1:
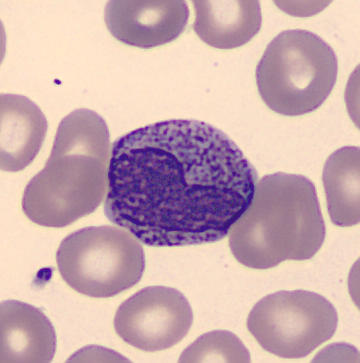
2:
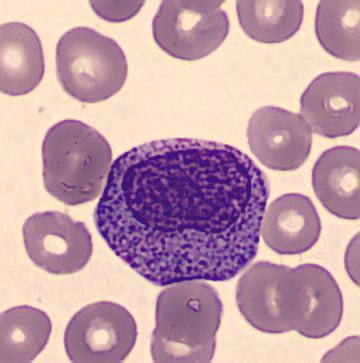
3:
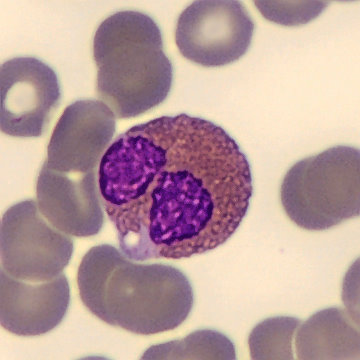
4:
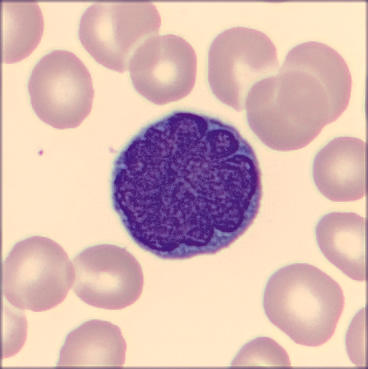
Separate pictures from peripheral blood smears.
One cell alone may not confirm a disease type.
1: metamyelocyte
2: promyelocyte
3: eosinophil
4: Sézary cell